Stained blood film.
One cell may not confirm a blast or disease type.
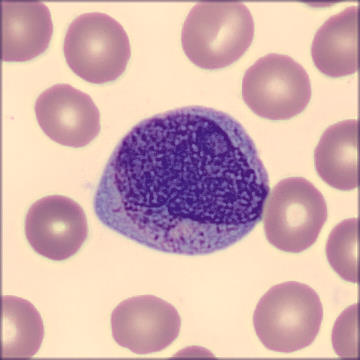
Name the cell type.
This is an acute promyelocytic leukemia (AML-M3) cell.